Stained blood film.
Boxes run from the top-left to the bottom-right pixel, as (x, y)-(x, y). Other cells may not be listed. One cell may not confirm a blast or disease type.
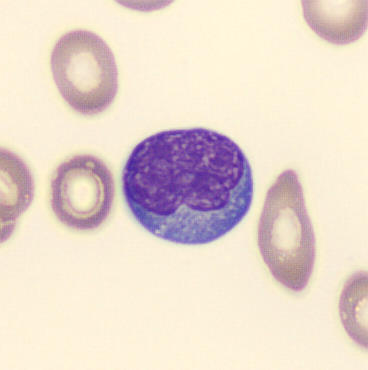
Hyperbasophilic/activated lymphocyte: (116, 121)-(260, 252)